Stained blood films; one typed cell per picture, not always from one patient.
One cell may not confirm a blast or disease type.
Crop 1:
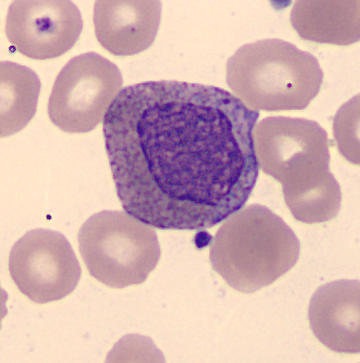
Myelocyte.
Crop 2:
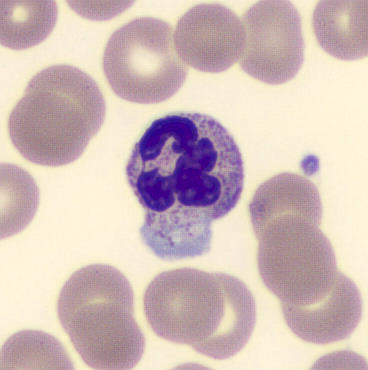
Neutrophil.
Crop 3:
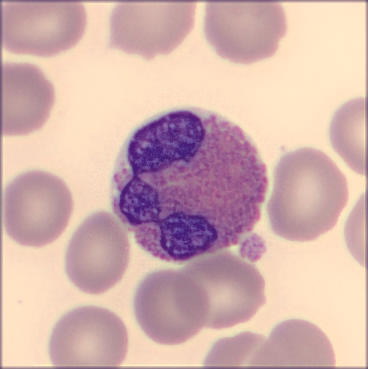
Eosinophil.
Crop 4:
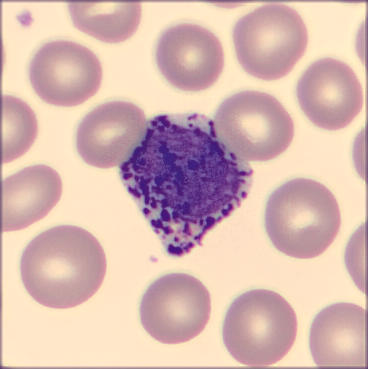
Basophil.